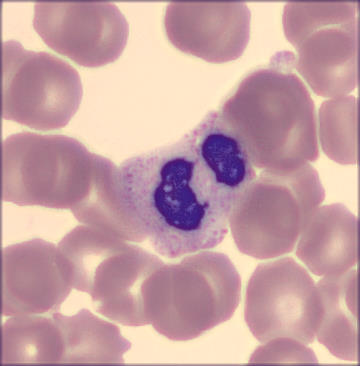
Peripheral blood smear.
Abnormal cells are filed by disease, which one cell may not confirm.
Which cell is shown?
This is a neutrophil.